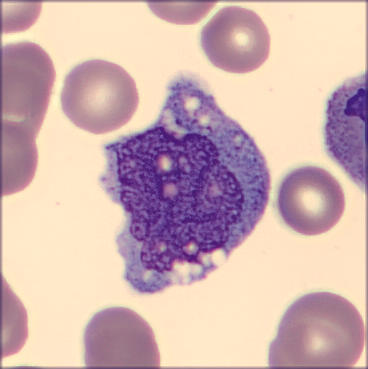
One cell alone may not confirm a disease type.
Stained blood film.
Cell type: monocyte.